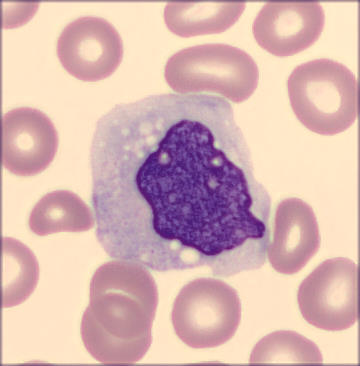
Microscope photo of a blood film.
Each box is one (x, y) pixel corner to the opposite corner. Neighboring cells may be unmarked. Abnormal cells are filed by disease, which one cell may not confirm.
Monocyte: (87, 89) to (267, 276)